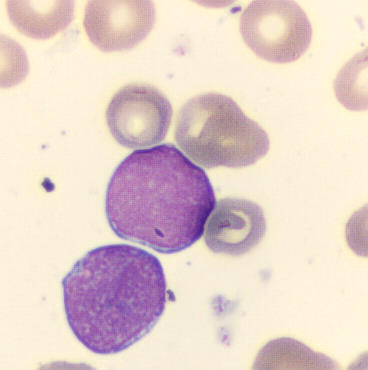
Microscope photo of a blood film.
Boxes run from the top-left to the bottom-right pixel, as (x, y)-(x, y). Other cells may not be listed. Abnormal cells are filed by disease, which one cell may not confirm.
(53, 231)-(164, 346): lymphoblast
(104, 140)-(216, 254): lymphoblast